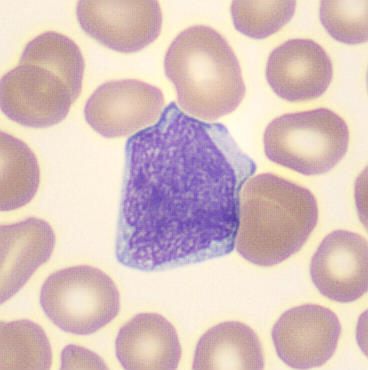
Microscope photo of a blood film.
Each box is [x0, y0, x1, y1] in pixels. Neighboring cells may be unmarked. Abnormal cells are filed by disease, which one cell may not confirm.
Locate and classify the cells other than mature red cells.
Undifferentiated blast: [107, 100, 254, 275]